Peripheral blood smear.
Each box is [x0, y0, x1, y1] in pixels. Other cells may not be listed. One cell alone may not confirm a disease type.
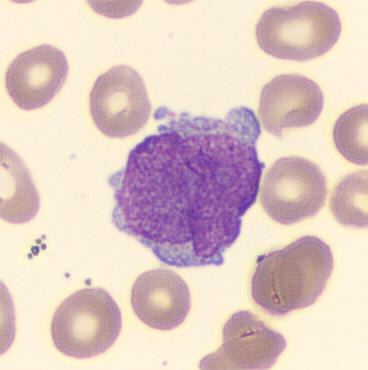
[107, 105, 268, 270]: acute promyelocytic leukemia (AML-M3) cell